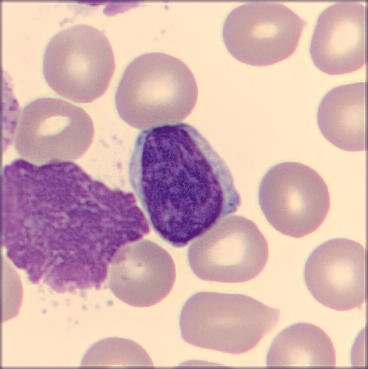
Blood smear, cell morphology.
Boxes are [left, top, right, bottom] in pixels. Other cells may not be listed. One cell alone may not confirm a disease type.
[4, 140, 132, 292]: lysed cell
[130, 119, 239, 247]: chronic lymphocytic leukemia cell